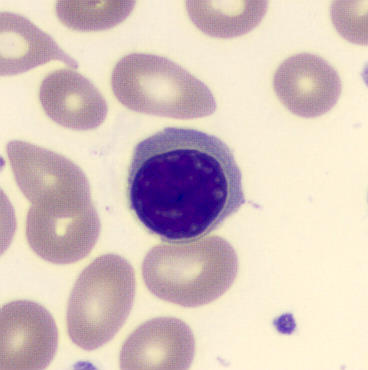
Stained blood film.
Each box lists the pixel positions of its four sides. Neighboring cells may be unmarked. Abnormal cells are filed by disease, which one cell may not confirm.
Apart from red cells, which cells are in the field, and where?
Erythroblast: left=127, top=123, right=244, bottom=240